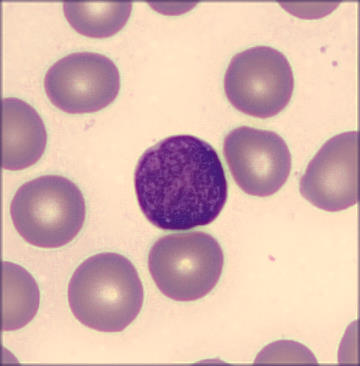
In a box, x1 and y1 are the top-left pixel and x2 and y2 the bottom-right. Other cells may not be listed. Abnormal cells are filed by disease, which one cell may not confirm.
Microscope photo of a blood film.
Follicular lymphoma cell: x1=130 y1=132 x2=227 y2=231